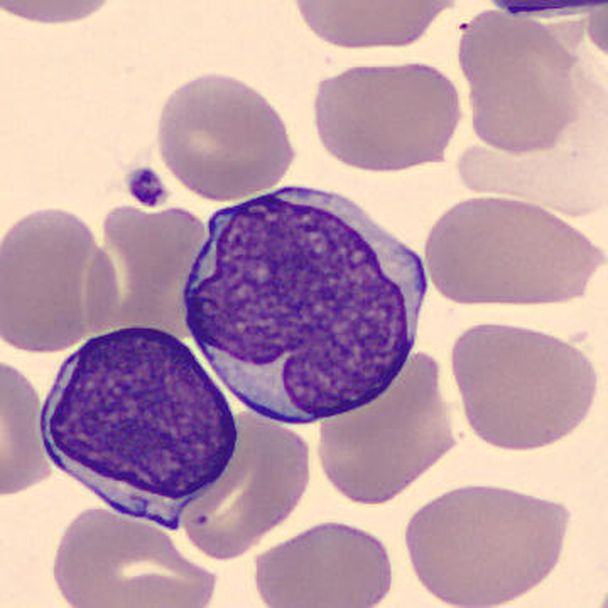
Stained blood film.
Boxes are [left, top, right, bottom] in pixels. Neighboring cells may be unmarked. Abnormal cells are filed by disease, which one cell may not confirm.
Marginal zone lymphoma cell: [41, 323, 239, 528]
Marginal zone lymphoma cell: [177, 184, 426, 430]